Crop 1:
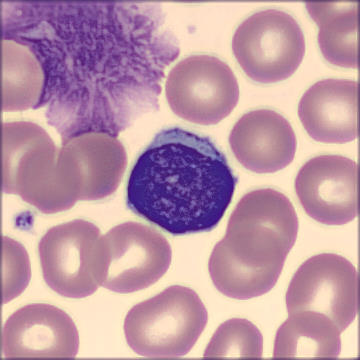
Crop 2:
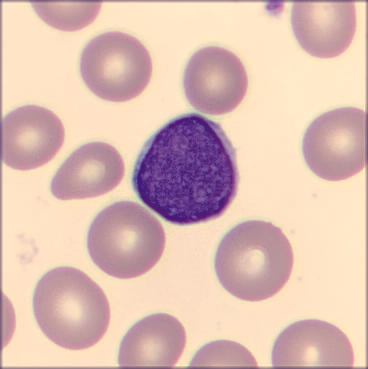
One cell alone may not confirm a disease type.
Stained blood films; one typed cell per picture, not always from one patient.
Crop 1: chronic lymphocytic leukemia cell
Crop 2: follicular lymphoma cell